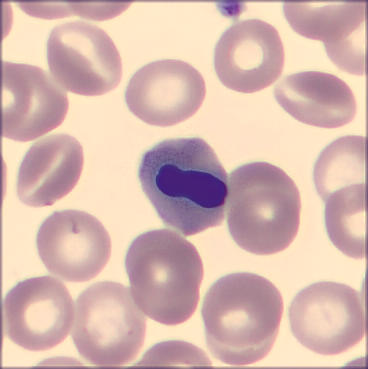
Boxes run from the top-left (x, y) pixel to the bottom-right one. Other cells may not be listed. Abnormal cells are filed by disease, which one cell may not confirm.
Microscope photo of a blood film.
(136, 135) to (228, 235): erythroblast